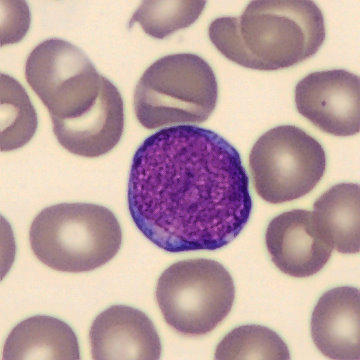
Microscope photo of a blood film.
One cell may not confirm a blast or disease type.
This is an undifferentiated blast.